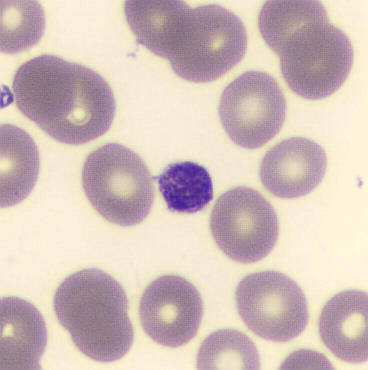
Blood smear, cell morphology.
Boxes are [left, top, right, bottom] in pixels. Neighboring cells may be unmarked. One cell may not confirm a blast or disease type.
Giant platelet: [159, 160, 215, 213]